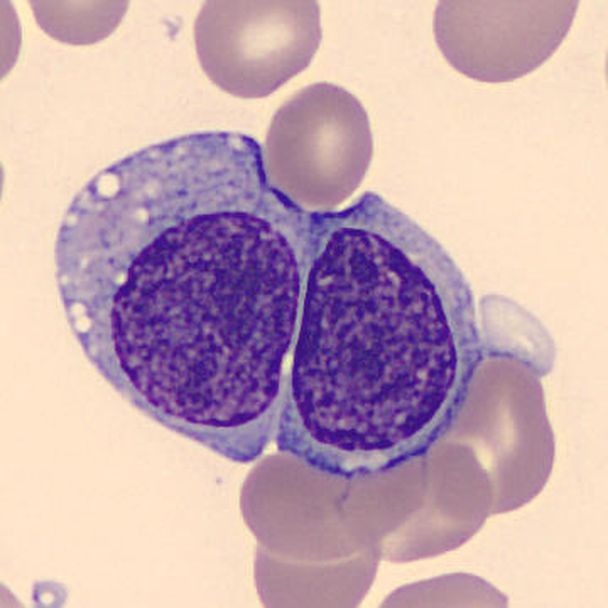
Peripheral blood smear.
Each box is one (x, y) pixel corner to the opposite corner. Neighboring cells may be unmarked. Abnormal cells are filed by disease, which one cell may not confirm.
Monoblast: (50, 129) to (304, 463)
Monoblast: (283, 186) to (484, 479)